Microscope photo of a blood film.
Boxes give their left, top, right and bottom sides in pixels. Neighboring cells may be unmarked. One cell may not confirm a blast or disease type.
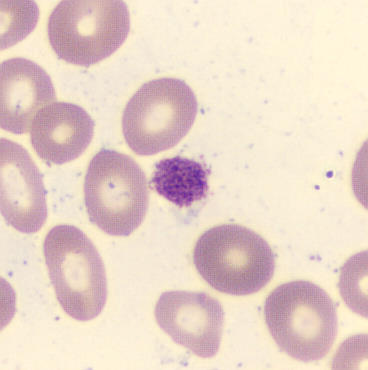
left=150, top=155, right=212, bottom=220: giant platelet